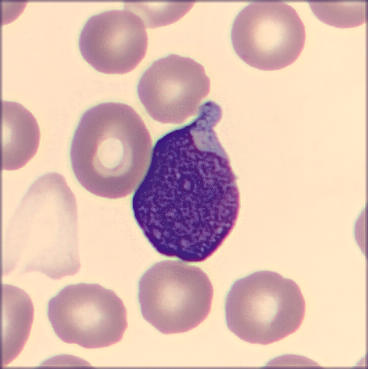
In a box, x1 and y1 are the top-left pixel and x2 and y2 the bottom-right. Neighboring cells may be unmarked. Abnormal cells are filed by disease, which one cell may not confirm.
Peripheral blood smear.
Undifferentiated blast: x1=129 y1=104 x2=242 y2=264